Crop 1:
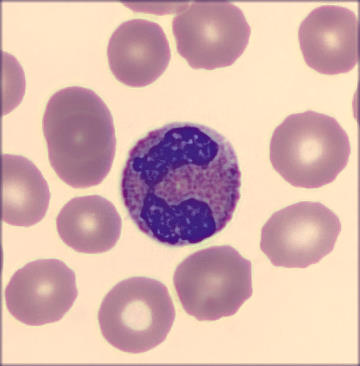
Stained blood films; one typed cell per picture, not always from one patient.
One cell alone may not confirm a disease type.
Eosinophil.
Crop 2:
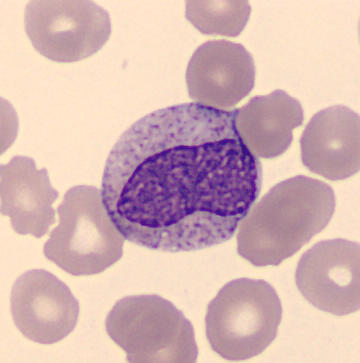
Metamyelocyte.
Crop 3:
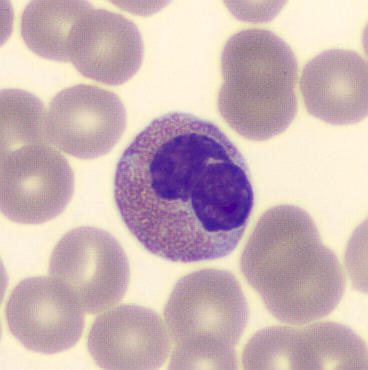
Eosinophil.
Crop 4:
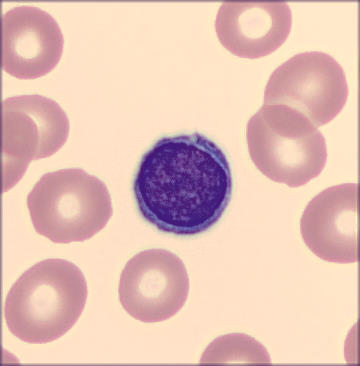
Lymphocyte.